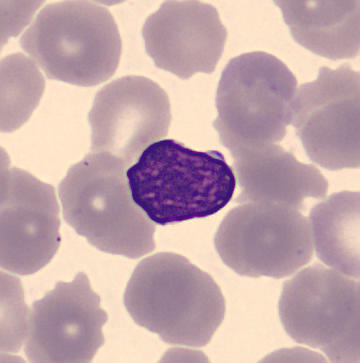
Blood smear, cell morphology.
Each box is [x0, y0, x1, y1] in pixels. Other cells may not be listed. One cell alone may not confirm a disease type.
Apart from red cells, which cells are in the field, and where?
Follicular lymphoma cell: [125, 137, 236, 225]